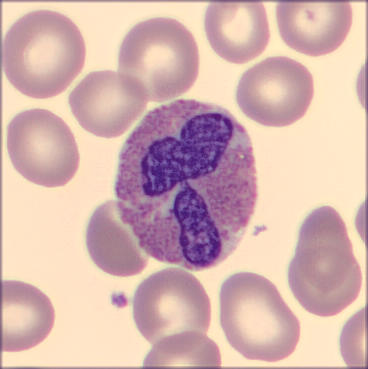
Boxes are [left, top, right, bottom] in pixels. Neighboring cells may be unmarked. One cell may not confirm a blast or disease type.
Microscope photo of a blood film.
Eosinophil: [113, 98, 259, 270]